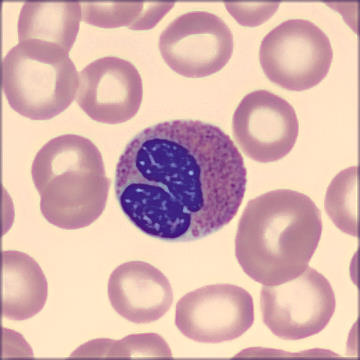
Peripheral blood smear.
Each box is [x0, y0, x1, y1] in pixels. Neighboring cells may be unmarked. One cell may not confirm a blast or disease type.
[114, 117, 249, 243]: eosinophil